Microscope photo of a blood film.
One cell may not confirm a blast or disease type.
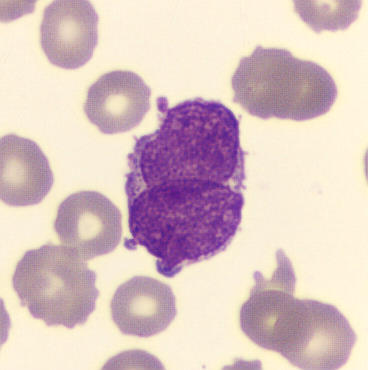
Classified as an acute promyelocytic leukemia (AML-M3) cell.